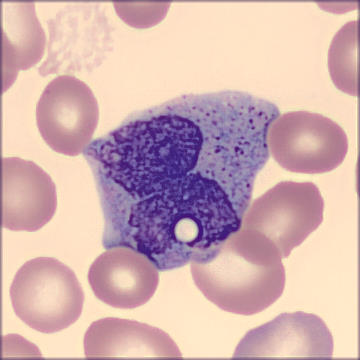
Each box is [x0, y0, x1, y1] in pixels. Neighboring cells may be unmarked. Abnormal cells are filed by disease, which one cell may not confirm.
Peripheral blood smear.
Monocyte: [85, 88, 277, 272]